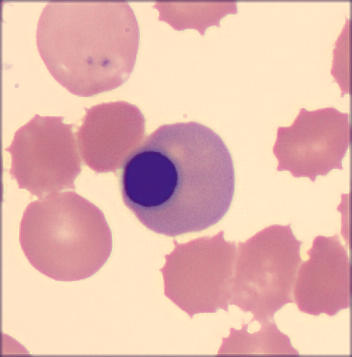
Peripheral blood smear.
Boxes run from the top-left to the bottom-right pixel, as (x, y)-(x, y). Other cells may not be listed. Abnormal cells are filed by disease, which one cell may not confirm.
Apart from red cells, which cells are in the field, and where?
Erythroblast: (121, 120)-(236, 237)